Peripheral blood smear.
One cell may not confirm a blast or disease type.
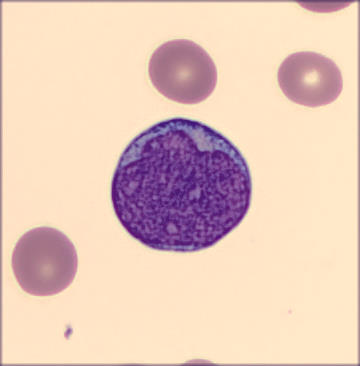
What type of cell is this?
This is a lymphoblast.